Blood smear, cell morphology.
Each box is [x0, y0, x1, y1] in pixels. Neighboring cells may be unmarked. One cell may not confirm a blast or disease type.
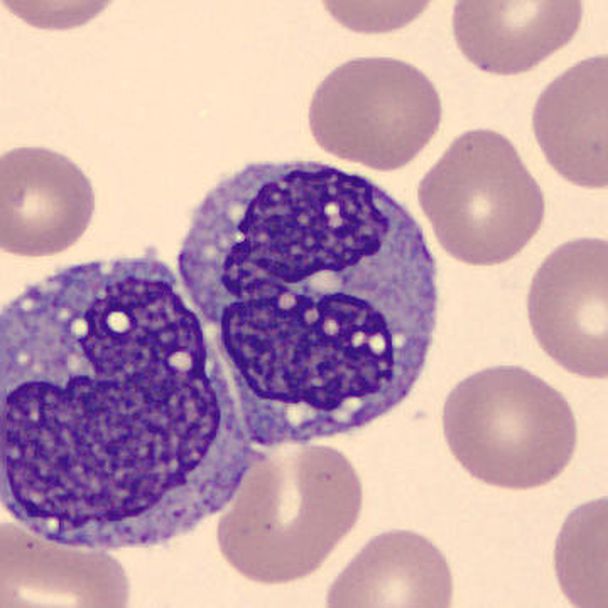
Monocyte: [1, 253, 251, 549]
Monocyte: [176, 157, 444, 447]